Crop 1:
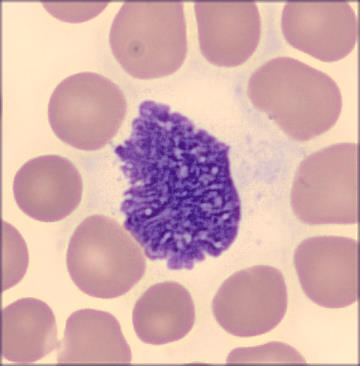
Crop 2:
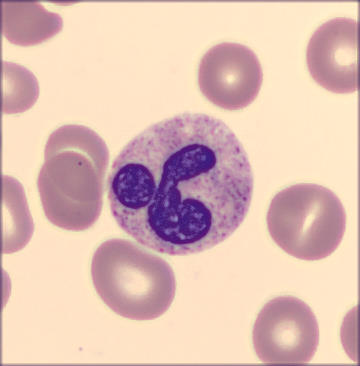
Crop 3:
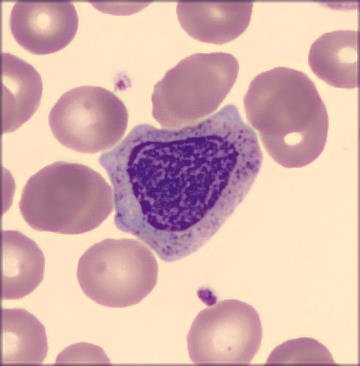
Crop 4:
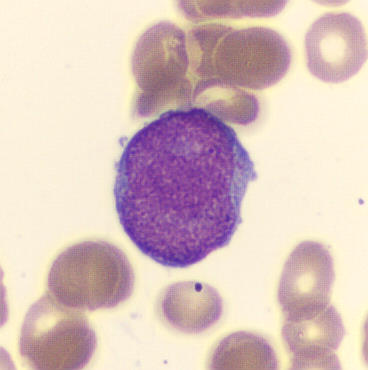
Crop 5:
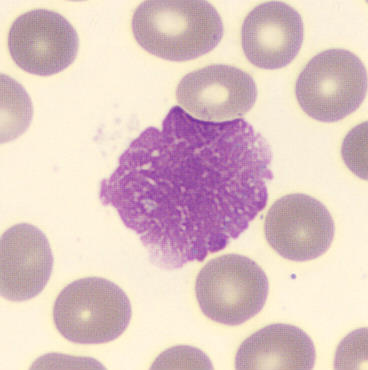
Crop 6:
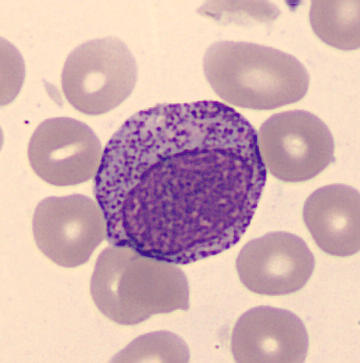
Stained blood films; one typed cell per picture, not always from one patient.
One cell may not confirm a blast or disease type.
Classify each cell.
Crop 1: lysed cell
Crop 2: neutrophil
Crop 3: myelocyte
Crop 4: acute promyelocytic leukemia (AML-M3) cell
Crop 5: lysed cell
Crop 6: promyelocyte